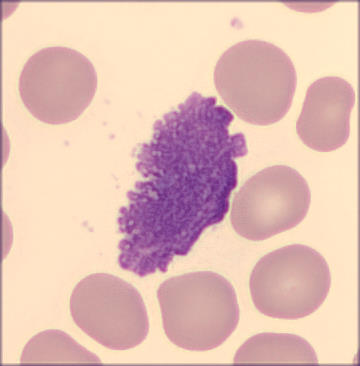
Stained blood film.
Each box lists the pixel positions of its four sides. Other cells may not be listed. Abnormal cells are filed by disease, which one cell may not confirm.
Lysed cell: left=113, top=94, right=246, bottom=276